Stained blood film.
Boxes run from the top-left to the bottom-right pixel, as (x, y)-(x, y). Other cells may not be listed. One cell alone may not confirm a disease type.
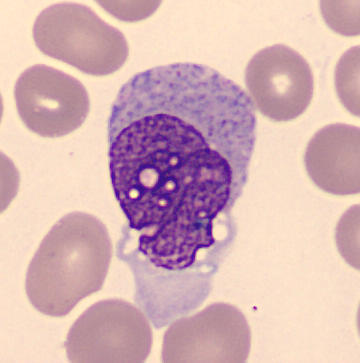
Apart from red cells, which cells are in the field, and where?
Monoblast: (106, 55)-(257, 331)